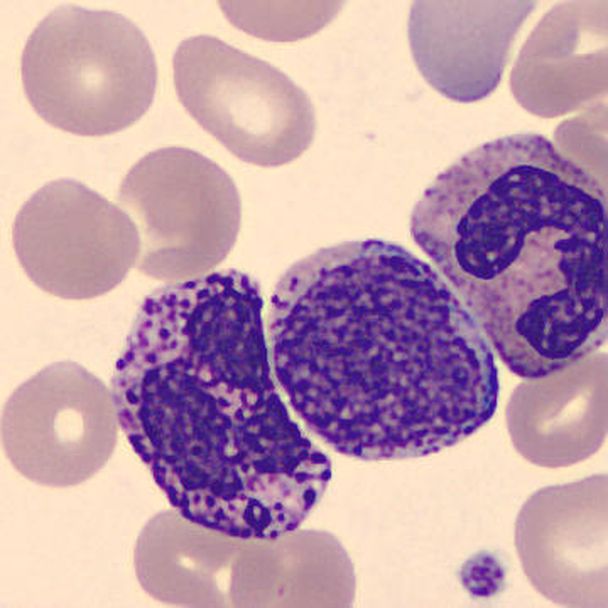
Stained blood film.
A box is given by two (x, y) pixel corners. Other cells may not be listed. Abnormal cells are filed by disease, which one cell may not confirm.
Basophil: (109, 265)-(334, 546)
Myeloblast: (269, 246)-(489, 478)